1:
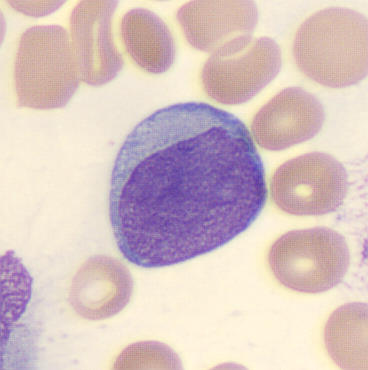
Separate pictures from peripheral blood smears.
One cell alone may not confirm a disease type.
Myeloblast.
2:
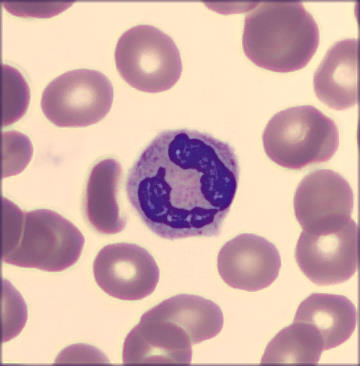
Neutrophil.